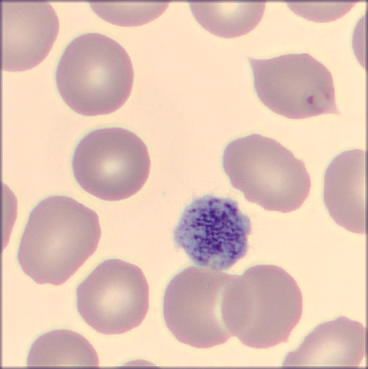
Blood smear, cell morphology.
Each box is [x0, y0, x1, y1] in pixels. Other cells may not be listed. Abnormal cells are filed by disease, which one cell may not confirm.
[170, 194, 250, 269]: giant platelet